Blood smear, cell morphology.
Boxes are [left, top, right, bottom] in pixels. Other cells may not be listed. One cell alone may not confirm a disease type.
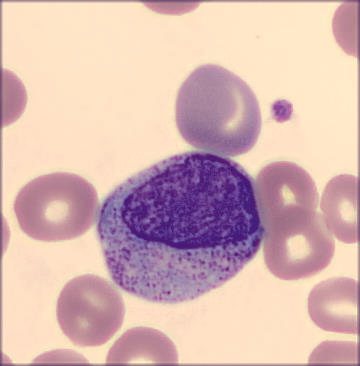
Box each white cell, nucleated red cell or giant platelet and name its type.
Myelocyte: [94, 151, 264, 306]